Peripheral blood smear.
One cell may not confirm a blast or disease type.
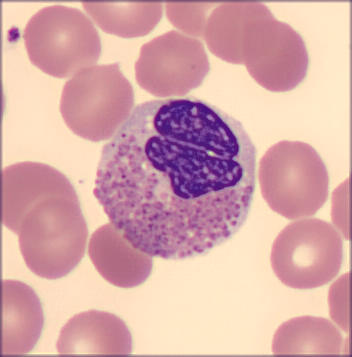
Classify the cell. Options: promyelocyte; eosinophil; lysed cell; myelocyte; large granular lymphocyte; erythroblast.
Eosinophil.